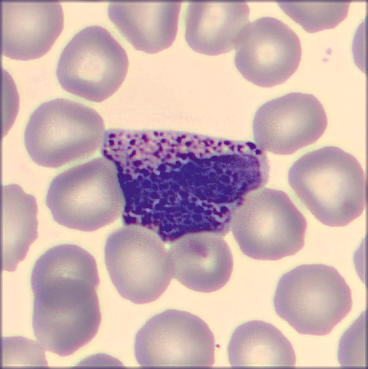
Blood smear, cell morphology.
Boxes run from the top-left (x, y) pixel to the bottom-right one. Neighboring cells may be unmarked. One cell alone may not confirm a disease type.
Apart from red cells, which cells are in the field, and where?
Basophil: (102, 125) to (269, 244)